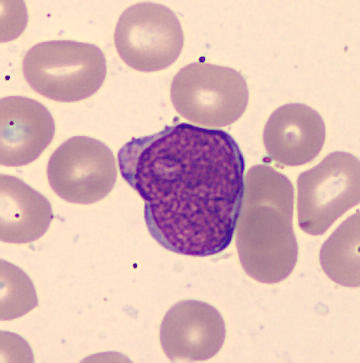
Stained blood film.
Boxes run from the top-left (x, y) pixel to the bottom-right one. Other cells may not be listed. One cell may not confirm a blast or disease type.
(118, 120) to (246, 257): undifferentiated blast